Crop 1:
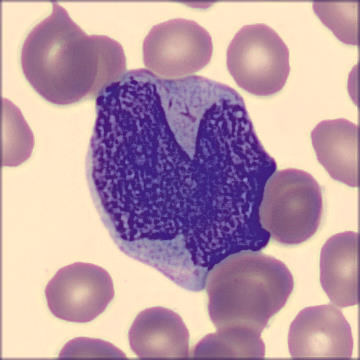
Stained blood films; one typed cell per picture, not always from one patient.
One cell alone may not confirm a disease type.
Acute promyelocytic leukemia (AML-M3) cell.
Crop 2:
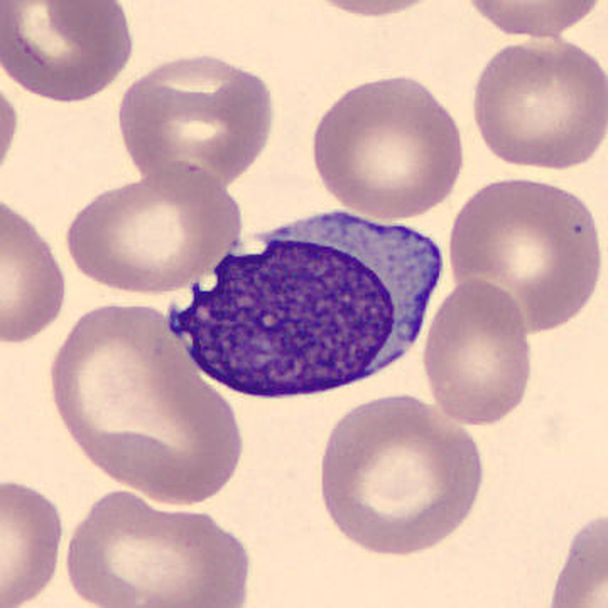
Hyperbasophilic/activated lymphocyte.
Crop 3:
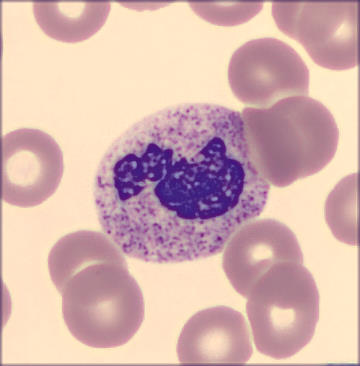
Neutrophil.
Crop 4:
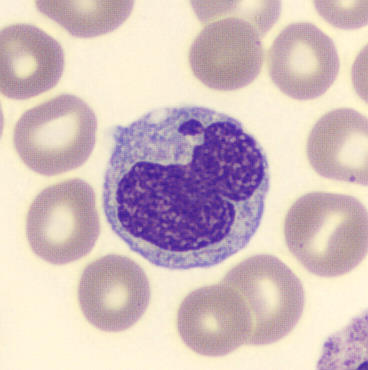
Monocyte.